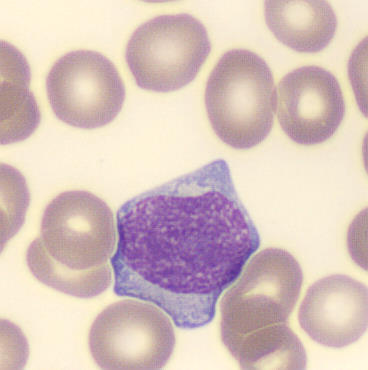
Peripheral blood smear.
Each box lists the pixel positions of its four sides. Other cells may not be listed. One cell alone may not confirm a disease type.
Undifferentiated blast: left=107, top=159, right=261, bottom=330